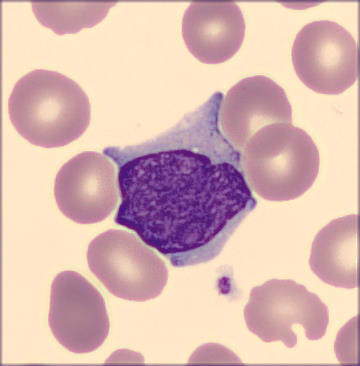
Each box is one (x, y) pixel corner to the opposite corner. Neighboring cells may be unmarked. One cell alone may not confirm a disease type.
Peripheral blood smear.
Follicular lymphoma cell: (112, 100) to (255, 267)